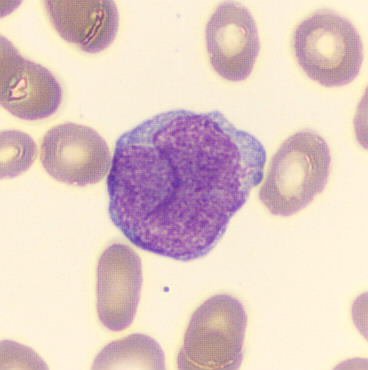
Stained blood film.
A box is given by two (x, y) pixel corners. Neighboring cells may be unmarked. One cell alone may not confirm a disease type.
Acute promyelocytic leukemia (AML-M3) cell: (103, 103)-(268, 262)